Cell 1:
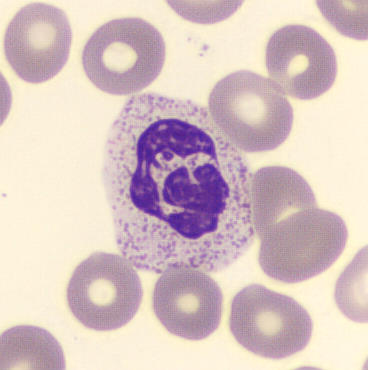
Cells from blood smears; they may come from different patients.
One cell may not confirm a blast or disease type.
Neutrophil.
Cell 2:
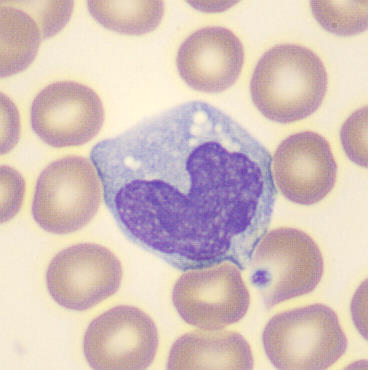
Monocyte.